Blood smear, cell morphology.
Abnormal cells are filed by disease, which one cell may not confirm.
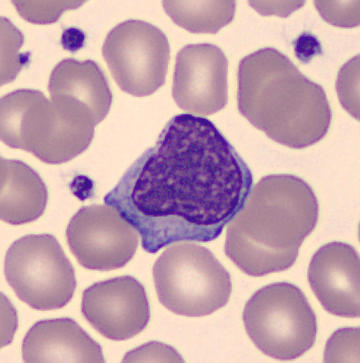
This is a hyperbasophilic/activated lymphocyte.